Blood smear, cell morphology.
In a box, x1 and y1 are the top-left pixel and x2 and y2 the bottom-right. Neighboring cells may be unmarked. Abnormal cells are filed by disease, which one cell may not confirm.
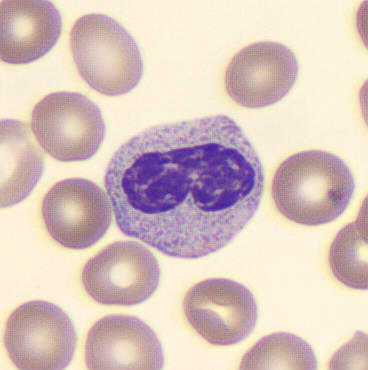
x1=103 y1=108 x2=269 y2=259: metamyelocyte